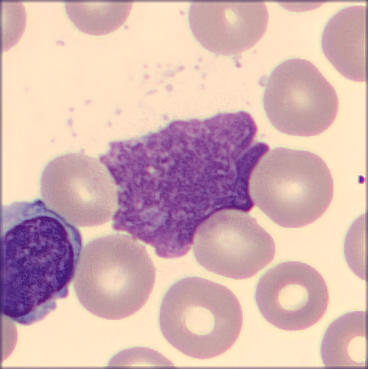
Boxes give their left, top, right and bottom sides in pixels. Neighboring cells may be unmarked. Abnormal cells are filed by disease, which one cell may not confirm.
Blood smear, cell morphology.
Lysed cell: left=99, top=113, right=264, bottom=260